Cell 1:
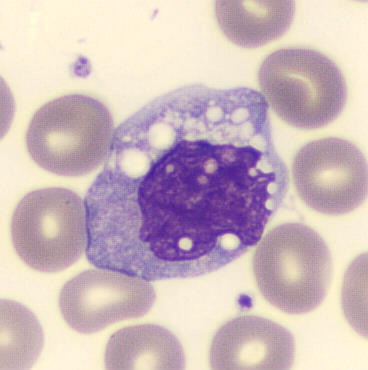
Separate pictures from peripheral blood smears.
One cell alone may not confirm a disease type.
Monocyte.
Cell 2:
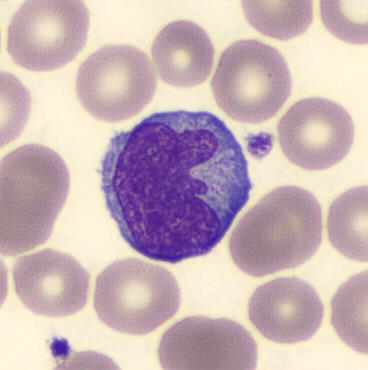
Hyperbasophilic/activated lymphocyte.
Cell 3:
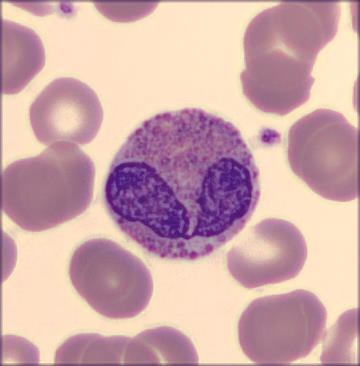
Eosinophil.
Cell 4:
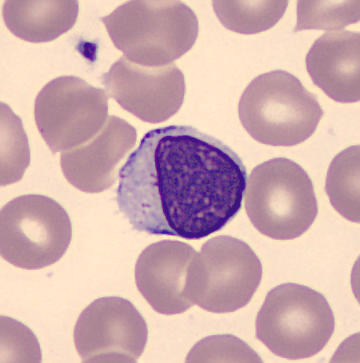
Large granular lymphocyte.